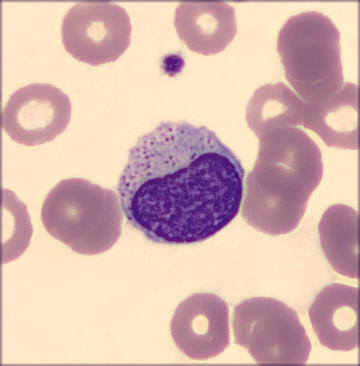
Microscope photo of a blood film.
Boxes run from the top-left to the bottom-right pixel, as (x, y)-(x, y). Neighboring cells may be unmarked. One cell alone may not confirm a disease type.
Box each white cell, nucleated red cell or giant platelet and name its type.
Large granular lymphocyte: (116, 119)-(246, 246)